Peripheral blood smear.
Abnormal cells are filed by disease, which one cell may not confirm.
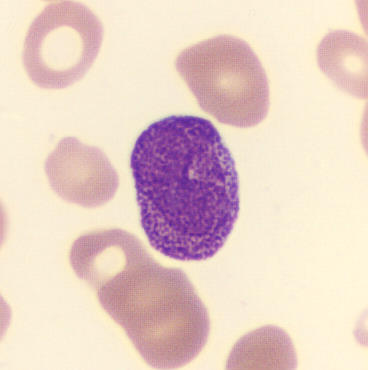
This is an acute promyelocytic leukemia (AML-M3) cell.